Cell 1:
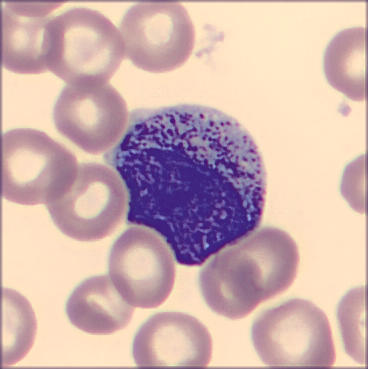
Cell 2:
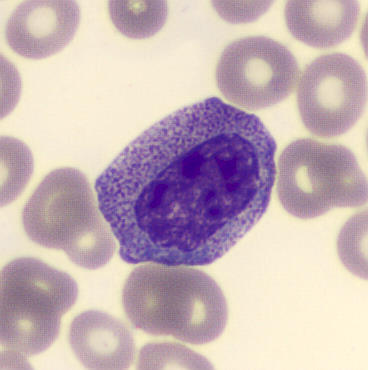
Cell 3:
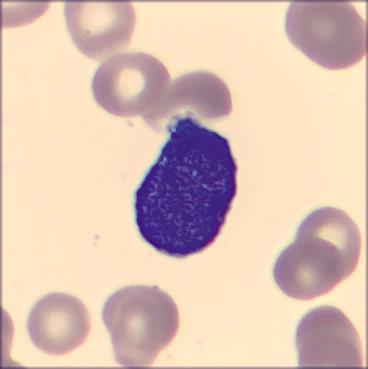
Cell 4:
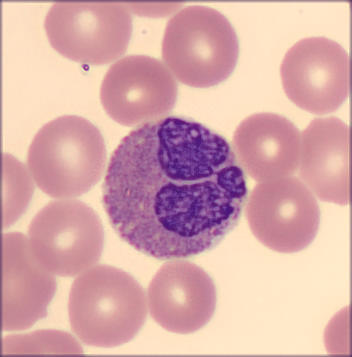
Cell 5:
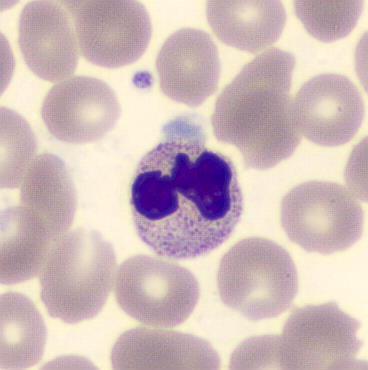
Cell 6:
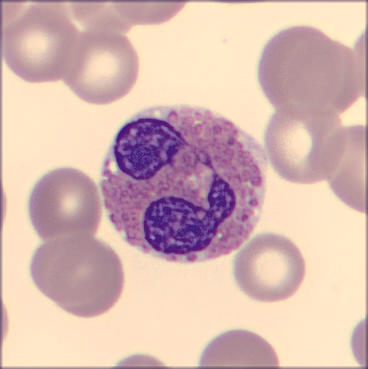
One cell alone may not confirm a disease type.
Stained blood films; one typed cell per picture, not always from one patient.
Cell 1: myelocyte
Cell 2: myelocyte
Cell 3: acute promyelocytic leukemia (AML-M3) cell
Cell 4: eosinophil
Cell 5: neutrophil
Cell 6: eosinophil